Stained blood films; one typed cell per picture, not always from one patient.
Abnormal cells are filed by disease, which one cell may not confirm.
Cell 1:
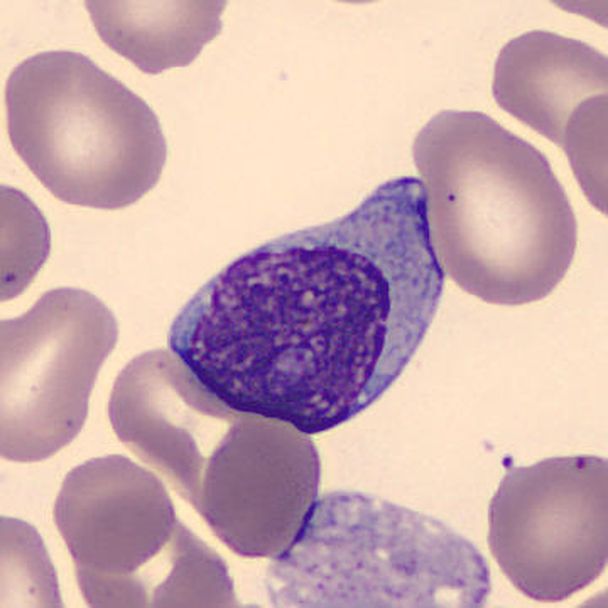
Myeloblast.
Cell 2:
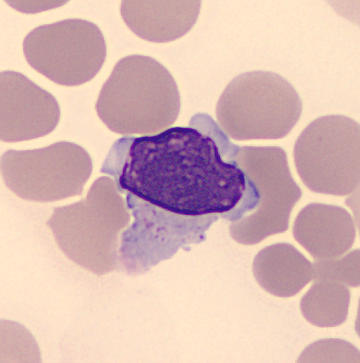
Large granular lymphocyte.